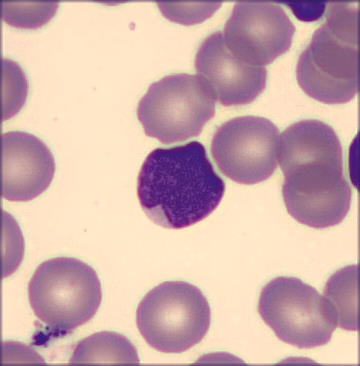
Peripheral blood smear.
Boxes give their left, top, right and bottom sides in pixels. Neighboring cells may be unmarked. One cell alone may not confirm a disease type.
left=133, top=138, right=225, bottom=230: follicular lymphoma cell